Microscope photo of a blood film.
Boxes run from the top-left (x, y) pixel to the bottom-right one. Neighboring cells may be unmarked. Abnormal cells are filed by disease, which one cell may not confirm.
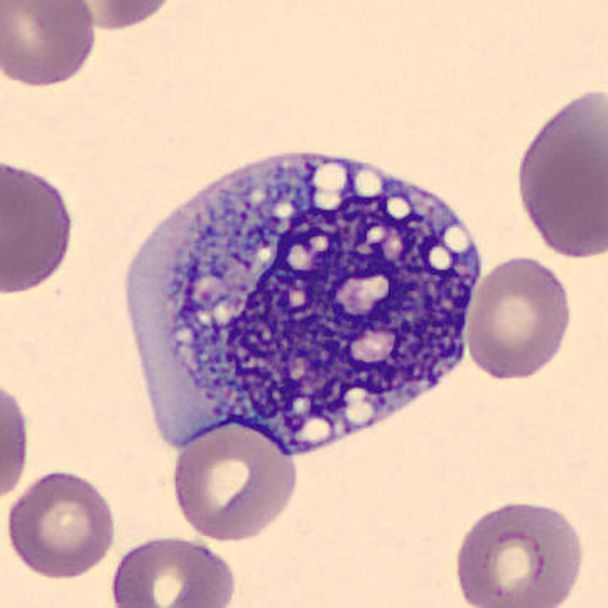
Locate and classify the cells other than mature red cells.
Promyelocyte: (130, 143) to (478, 459)